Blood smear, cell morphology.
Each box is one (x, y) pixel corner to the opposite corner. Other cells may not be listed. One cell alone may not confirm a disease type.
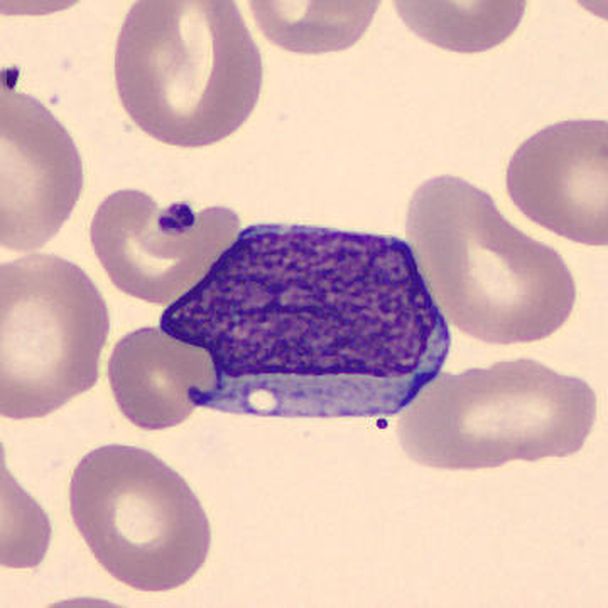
Myeloblast: (159, 219) to (446, 417)